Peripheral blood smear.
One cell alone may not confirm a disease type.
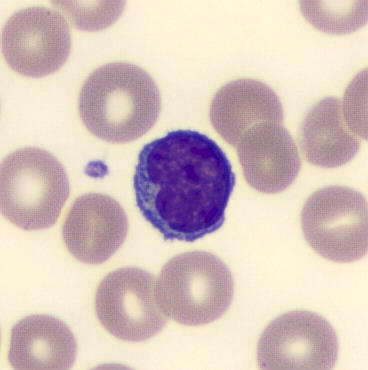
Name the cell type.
Lymphocyte.